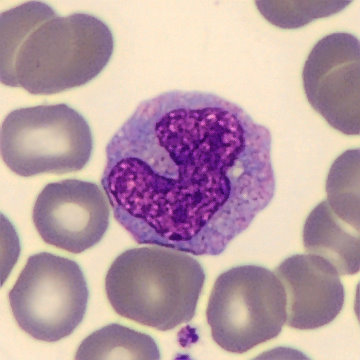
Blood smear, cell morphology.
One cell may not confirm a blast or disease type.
Classified as a monocyte.